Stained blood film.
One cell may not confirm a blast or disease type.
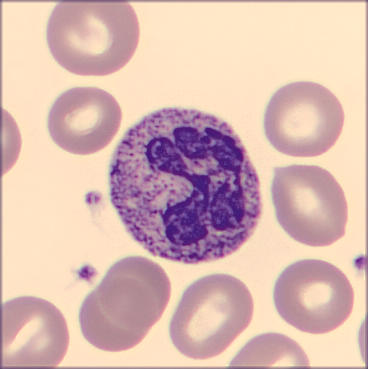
Neutrophil.